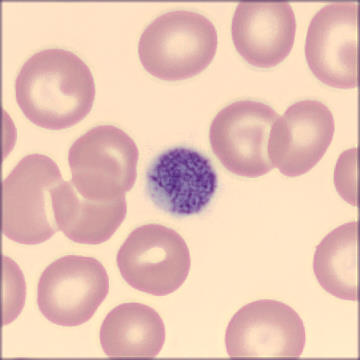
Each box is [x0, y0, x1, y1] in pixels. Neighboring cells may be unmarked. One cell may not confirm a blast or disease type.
Microscope photo of a blood film.
Giant platelet: [146, 146, 217, 216]